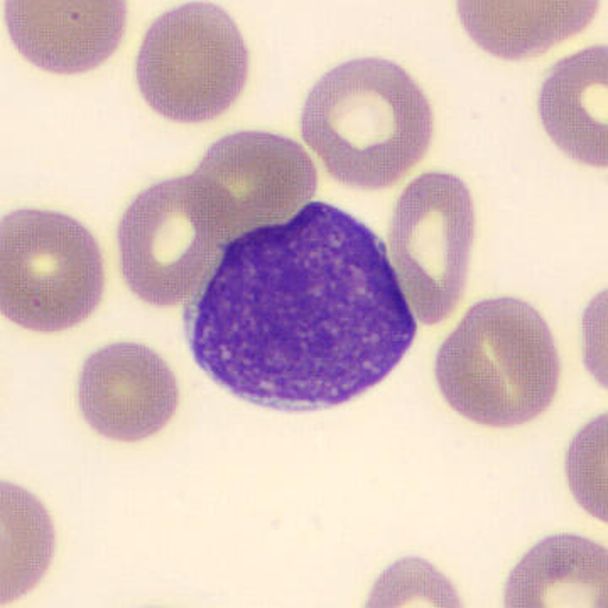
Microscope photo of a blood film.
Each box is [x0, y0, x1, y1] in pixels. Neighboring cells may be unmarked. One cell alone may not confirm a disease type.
Undifferentiated blast: [178, 200, 417, 419]